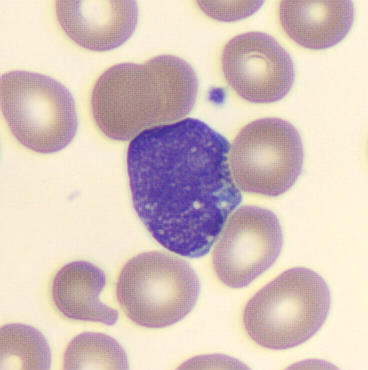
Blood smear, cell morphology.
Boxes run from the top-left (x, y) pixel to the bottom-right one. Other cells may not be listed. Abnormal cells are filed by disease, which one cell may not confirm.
Myeloblast: (123, 116) to (243, 259)